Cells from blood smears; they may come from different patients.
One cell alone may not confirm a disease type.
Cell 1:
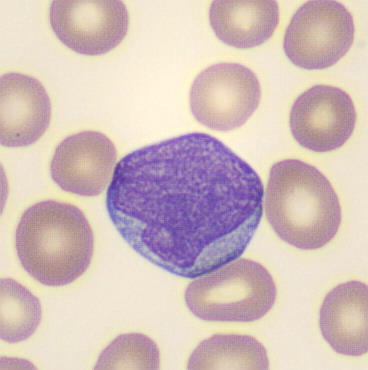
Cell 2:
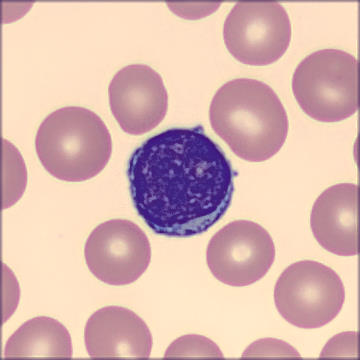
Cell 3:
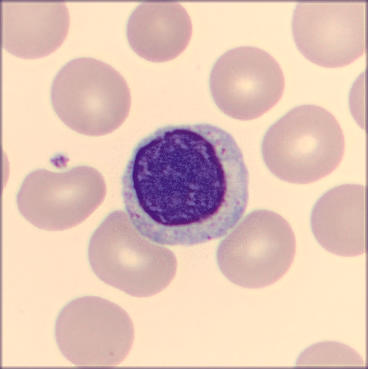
Cell 1: undifferentiated blast
Cell 2: chronic lymphocytic leukemia cell
Cell 3: large granular lymphocyte